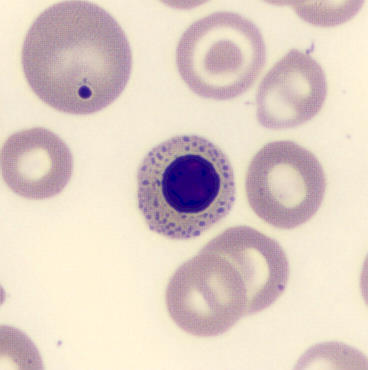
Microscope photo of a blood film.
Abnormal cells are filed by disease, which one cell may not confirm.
This is an erythroblast.